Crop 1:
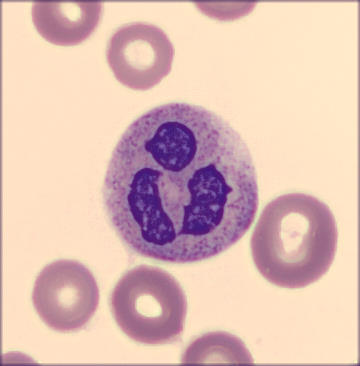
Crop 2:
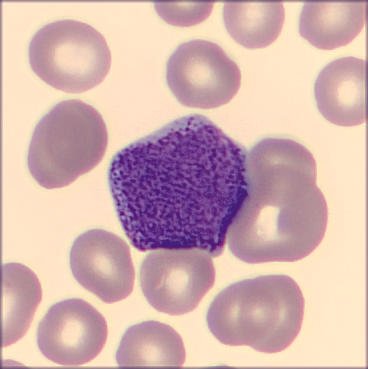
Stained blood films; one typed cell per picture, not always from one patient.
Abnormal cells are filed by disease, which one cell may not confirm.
Crop 1: neutrophil
Crop 2: myeloblast